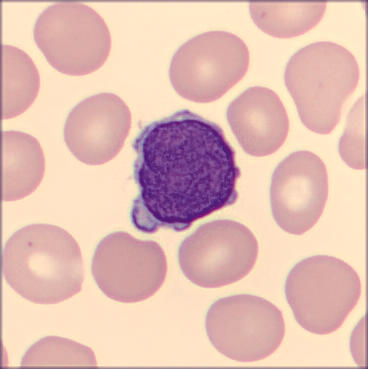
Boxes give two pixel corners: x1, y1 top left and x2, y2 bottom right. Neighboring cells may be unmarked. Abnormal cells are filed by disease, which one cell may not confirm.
Stained blood film.
x1=129 y1=107 x2=240 y2=233: Sézary cell